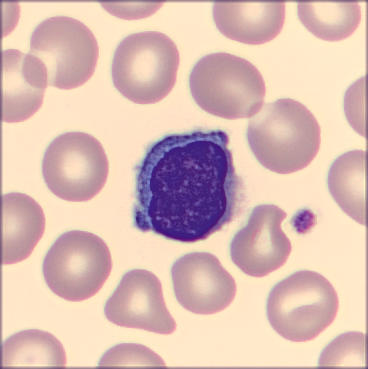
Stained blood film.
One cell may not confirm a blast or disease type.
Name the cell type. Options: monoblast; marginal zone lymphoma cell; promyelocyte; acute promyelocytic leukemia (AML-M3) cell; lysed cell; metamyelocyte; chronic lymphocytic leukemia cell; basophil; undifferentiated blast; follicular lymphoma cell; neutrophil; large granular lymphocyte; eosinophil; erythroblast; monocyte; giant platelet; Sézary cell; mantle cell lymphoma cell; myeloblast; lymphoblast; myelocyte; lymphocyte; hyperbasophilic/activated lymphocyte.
Lymphocyte.